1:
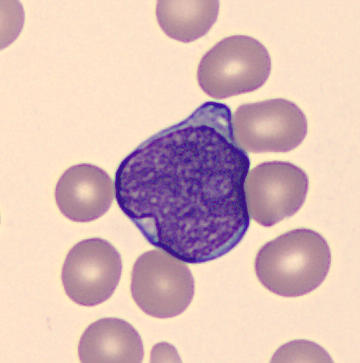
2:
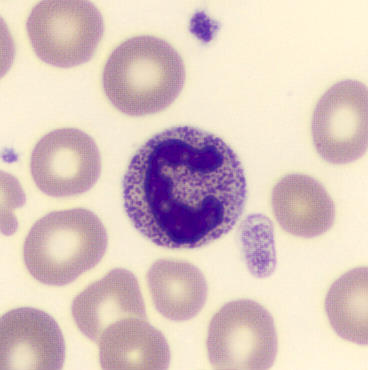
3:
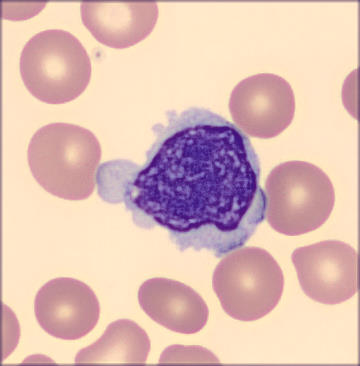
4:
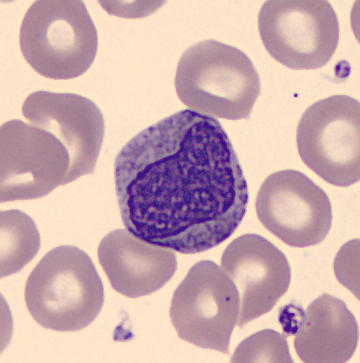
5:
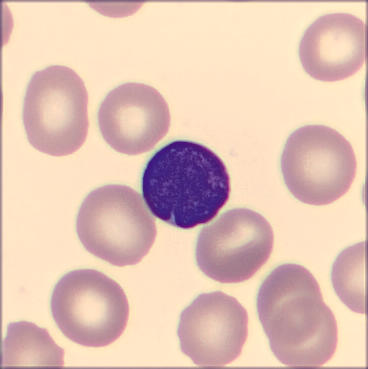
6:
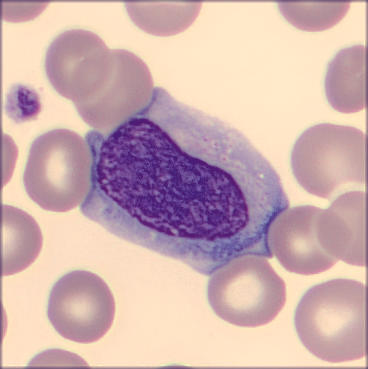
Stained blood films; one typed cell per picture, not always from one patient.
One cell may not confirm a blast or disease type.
1: lymphoblast
2: neutrophil
3: lymphocyte
4: metamyelocyte
5: follicular lymphoma cell
6: hyperbasophilic/activated lymphocyte